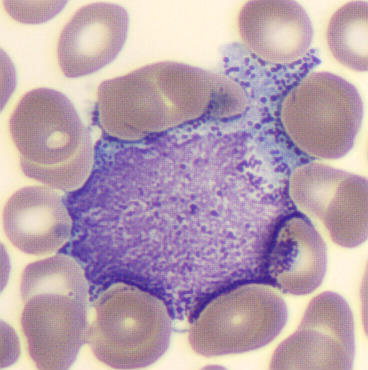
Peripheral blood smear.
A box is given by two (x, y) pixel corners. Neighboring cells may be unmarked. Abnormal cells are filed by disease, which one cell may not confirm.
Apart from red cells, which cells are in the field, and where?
Myeloblast: (61, 89)-(312, 327)